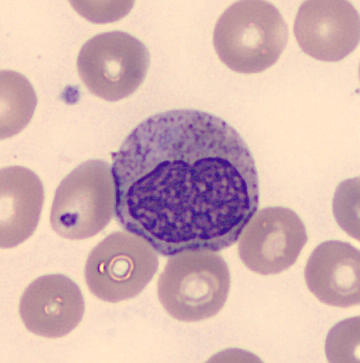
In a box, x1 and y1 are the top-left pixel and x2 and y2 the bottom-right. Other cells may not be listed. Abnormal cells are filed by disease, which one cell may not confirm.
Blood smear, cell morphology.
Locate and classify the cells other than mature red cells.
Myelocyte: x1=109 y1=107 x2=262 y2=257